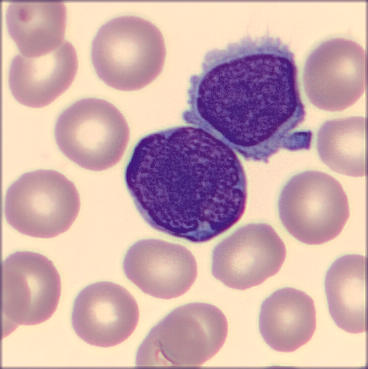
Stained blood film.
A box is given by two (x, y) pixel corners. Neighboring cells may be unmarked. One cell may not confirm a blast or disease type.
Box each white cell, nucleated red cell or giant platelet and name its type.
Lymphoblast: (123, 123)-(248, 242)
Lymphocyte: (181, 24)-(319, 145)